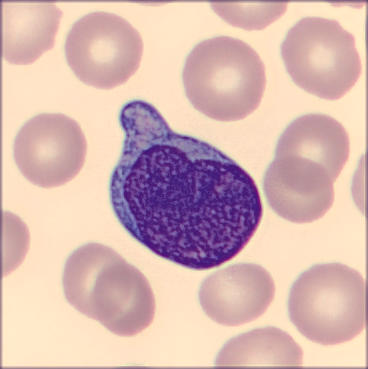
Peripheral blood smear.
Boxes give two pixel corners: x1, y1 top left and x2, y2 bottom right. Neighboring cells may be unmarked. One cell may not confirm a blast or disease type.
x1=106 y1=118 x2=262 y2=271: lymphoblast